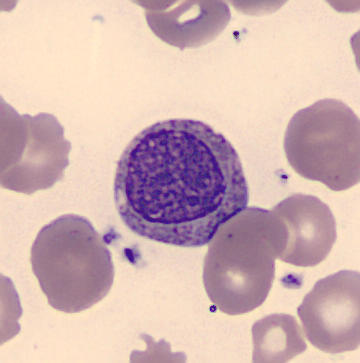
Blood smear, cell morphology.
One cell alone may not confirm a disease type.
The cell is a myelocyte.